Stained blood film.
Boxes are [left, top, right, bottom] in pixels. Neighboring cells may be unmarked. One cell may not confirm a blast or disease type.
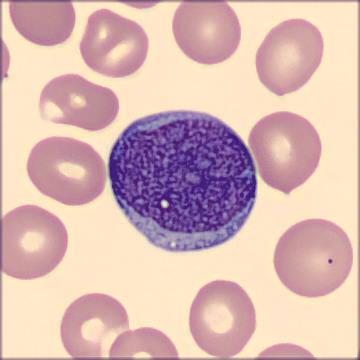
Undifferentiated blast: [107, 106, 259, 253]